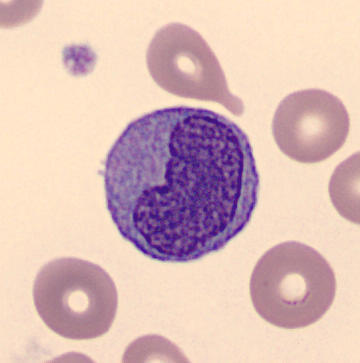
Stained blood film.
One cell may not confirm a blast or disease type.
Cell type: monoblast.